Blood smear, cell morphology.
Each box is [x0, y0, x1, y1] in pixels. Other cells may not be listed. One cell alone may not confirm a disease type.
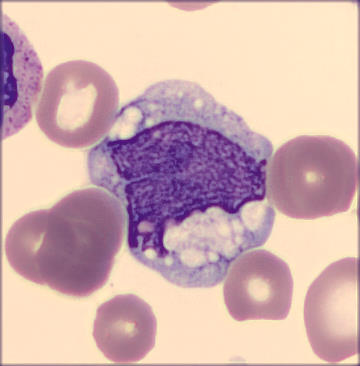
Monocyte: [86, 77, 269, 292]